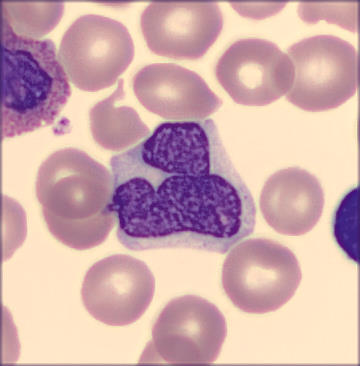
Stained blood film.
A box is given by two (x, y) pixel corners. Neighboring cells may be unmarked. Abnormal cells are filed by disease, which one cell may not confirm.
Monocyte: (107, 119)-(256, 255)
Monocyte: (330, 180)-(359, 269)